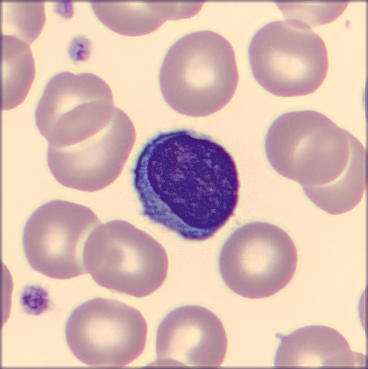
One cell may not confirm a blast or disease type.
Blood smear, cell morphology.
Cell type: lymphocyte.